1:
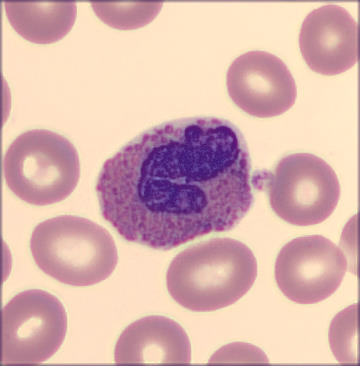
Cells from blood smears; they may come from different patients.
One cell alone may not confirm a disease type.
Eosinophil.
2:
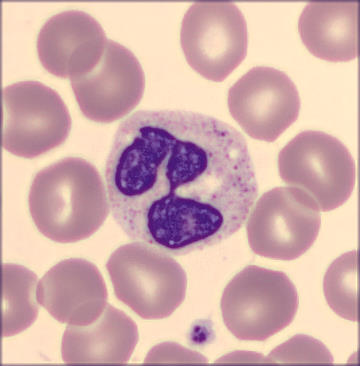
Neutrophil.
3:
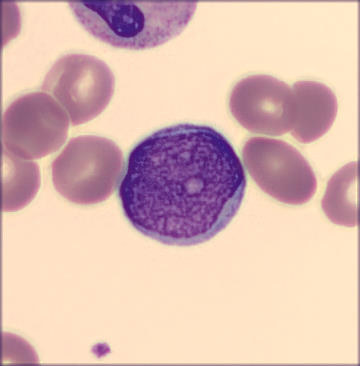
Lymphoblast.